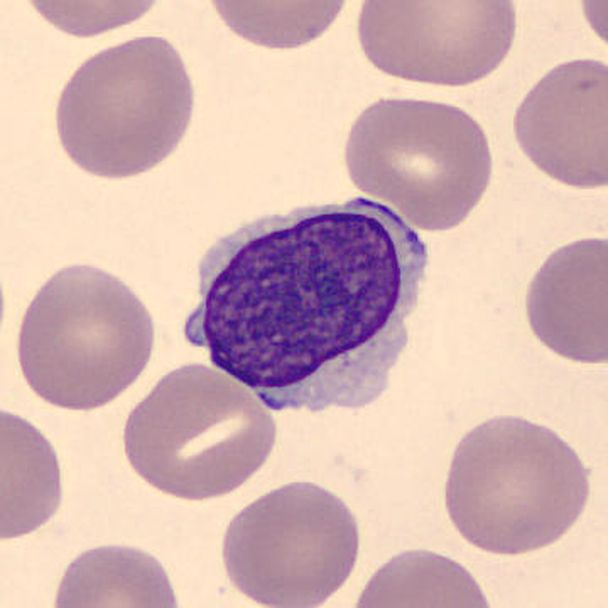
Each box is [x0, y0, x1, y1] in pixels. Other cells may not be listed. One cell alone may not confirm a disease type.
Blood smear, cell morphology.
Marginal zone lymphoma cell: [190, 196, 428, 416]